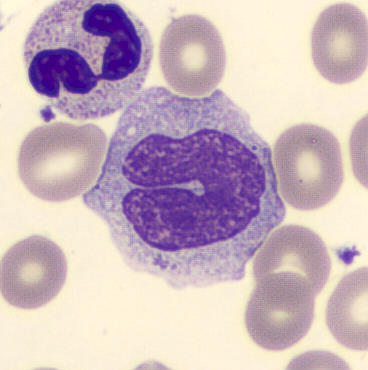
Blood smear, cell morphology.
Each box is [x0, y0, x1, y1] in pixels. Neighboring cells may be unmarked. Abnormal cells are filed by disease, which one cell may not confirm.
[86, 83, 283, 291]: monocyte